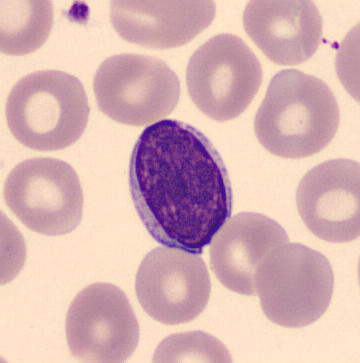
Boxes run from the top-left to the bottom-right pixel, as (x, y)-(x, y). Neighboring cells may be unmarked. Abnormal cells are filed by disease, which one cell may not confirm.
Peripheral blood smear.
(126, 118)-(233, 255): chronic lymphocytic leukemia cell